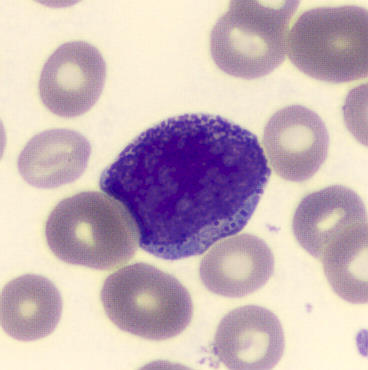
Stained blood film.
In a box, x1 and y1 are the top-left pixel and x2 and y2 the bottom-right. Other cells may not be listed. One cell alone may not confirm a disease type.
Promyelocyte: x1=98 y1=106 x2=274 y2=259